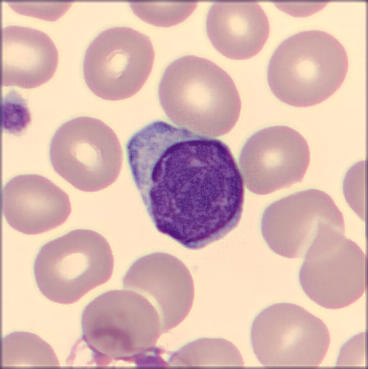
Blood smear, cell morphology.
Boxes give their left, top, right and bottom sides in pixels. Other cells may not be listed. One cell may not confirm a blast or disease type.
left=128, top=119, right=244, bottom=249: chronic lymphocytic leukemia cell